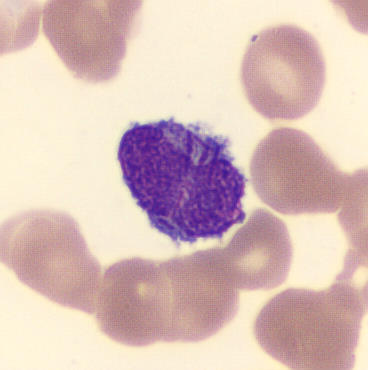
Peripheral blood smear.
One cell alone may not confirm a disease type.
Acute promyelocytic leukemia (AML-M3) cell.